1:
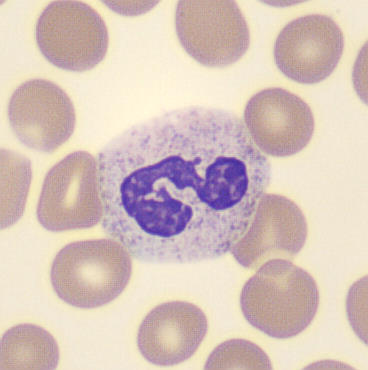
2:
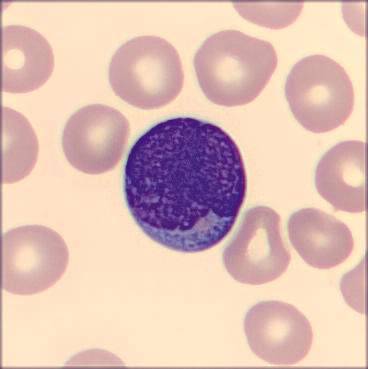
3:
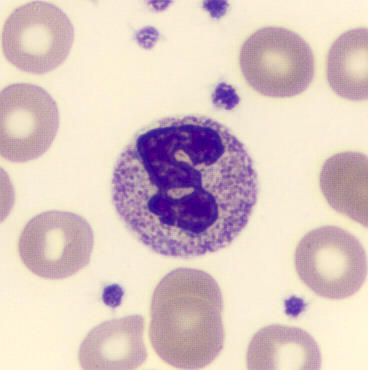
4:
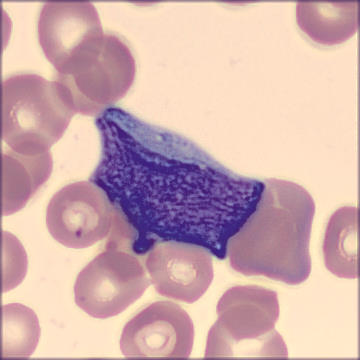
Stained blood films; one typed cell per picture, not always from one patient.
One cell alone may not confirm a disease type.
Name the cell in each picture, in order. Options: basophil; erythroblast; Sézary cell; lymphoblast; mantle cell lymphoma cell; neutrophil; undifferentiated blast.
1: neutrophil
2: lymphoblast
3: neutrophil
4: lymphoblast